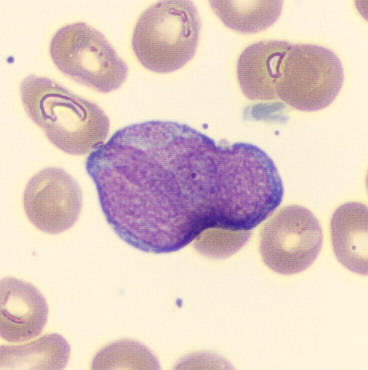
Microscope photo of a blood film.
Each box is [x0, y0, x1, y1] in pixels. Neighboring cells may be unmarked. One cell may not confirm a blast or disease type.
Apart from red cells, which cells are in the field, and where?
Acute promyelocytic leukemia (AML-M3) cell: [84, 116, 284, 259]